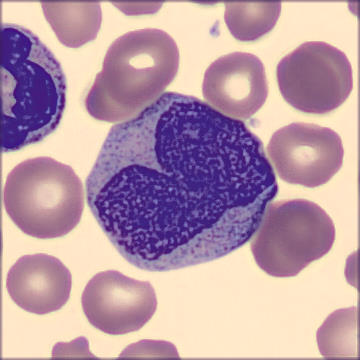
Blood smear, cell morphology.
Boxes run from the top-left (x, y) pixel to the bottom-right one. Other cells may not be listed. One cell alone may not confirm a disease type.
(84, 88) to (278, 273): acute promyelocytic leukemia (AML-M3) cell